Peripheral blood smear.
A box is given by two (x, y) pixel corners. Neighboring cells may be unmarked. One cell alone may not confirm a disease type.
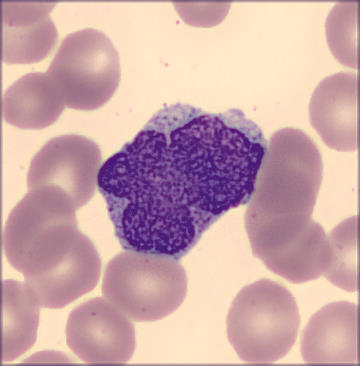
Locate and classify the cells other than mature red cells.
Acute promyelocytic leukemia (AML-M3) cell: (96, 100)-(267, 259)